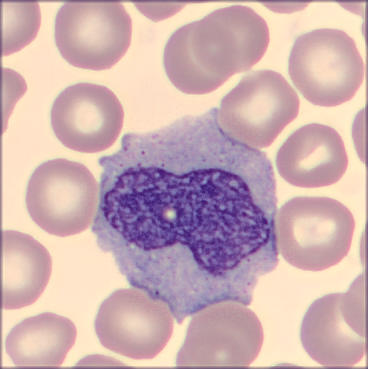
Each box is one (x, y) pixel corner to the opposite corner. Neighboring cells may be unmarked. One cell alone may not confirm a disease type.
Blood smear, cell morphology.
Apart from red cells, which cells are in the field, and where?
Monocyte: (90, 113) to (276, 323)